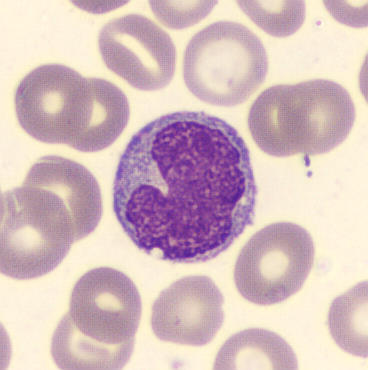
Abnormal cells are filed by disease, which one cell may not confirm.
Stained blood film.
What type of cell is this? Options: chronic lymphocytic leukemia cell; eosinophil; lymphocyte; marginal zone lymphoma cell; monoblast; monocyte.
Monocyte.